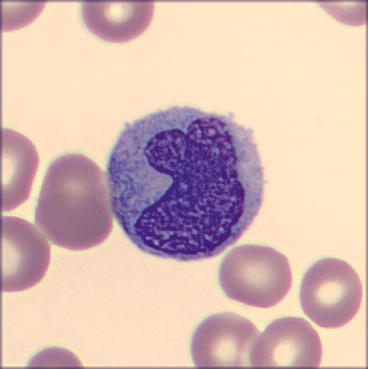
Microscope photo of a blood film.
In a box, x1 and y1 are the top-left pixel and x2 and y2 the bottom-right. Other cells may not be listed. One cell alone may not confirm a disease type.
Monocyte: x1=104 y1=102 x2=265 y2=261